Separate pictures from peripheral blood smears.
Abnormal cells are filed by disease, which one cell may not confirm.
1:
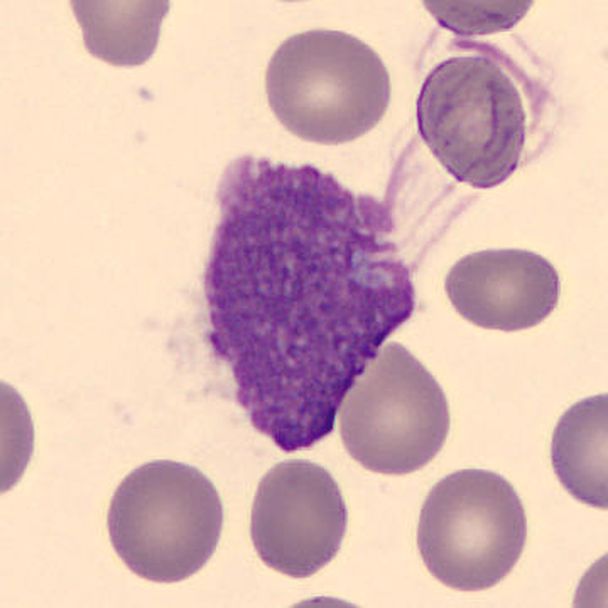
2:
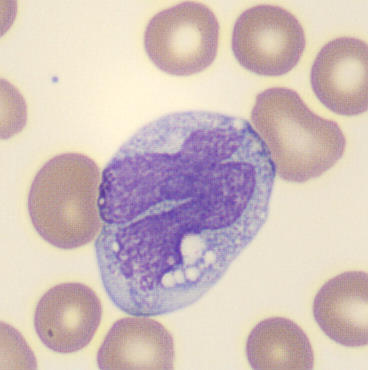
1: lysed cell
2: monocyte